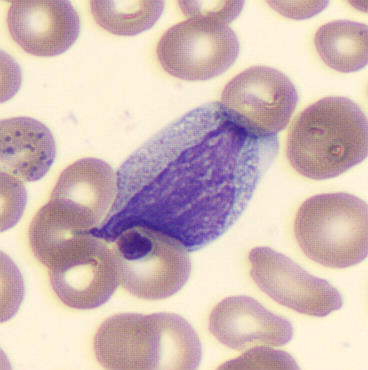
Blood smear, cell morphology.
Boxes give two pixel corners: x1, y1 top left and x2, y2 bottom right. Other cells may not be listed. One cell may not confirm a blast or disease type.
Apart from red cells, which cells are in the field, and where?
Myelocyte: x1=98 y1=100 x2=281 y2=257